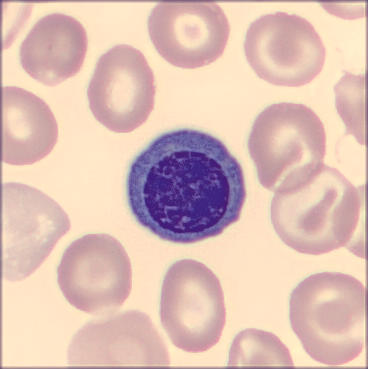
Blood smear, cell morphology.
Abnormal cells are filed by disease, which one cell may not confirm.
Classified as an erythroblast.